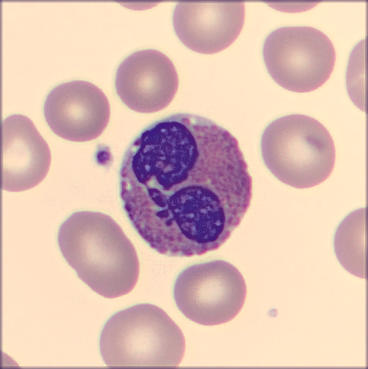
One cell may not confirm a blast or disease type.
Blood smear, cell morphology.
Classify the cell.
This is an eosinophil.